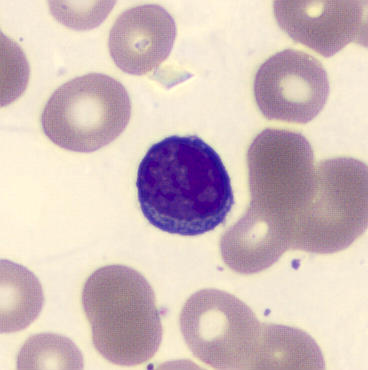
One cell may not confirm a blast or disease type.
Stained blood film.
The cell is a lymphocyte.